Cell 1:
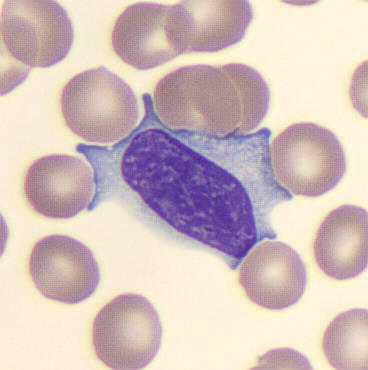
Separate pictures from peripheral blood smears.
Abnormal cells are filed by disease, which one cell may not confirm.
Hyperbasophilic/activated lymphocyte.
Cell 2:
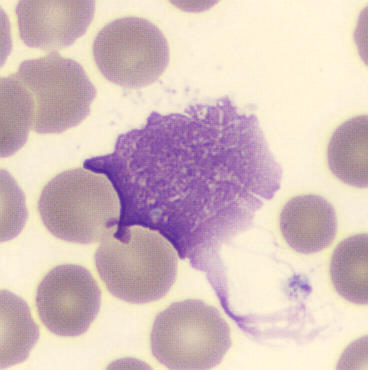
Lysed cell.
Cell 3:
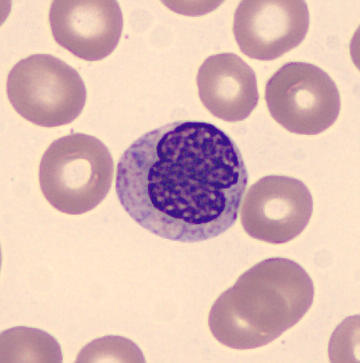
Metamyelocyte.